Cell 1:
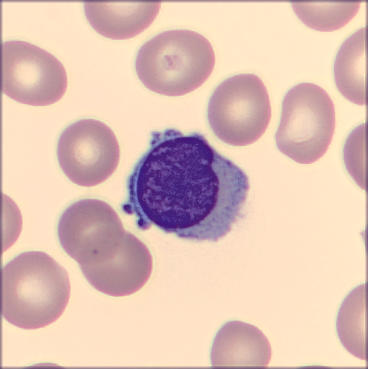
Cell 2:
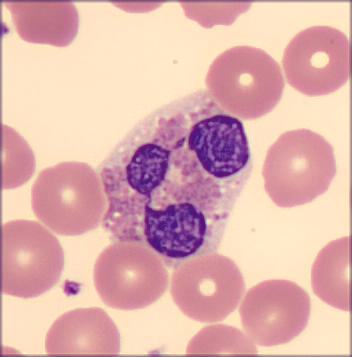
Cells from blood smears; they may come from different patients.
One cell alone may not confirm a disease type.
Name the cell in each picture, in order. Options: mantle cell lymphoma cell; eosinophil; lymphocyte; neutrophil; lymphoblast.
Cell 1: lymphocyte
Cell 2: eosinophil